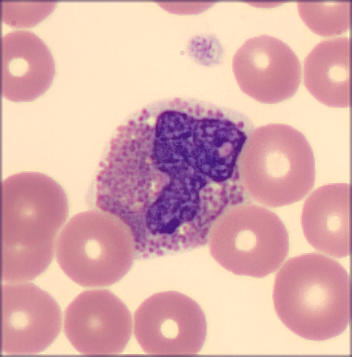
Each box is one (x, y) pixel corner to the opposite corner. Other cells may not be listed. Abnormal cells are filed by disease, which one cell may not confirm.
Microscope photo of a blood film.
Eosinophil: (92, 94) to (251, 259)